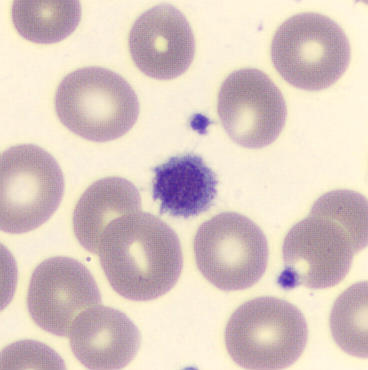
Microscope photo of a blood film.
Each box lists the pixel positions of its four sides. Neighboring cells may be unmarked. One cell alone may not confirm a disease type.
Giant platelet: left=151, top=152, right=219, bottom=219